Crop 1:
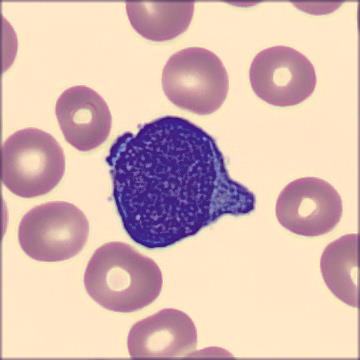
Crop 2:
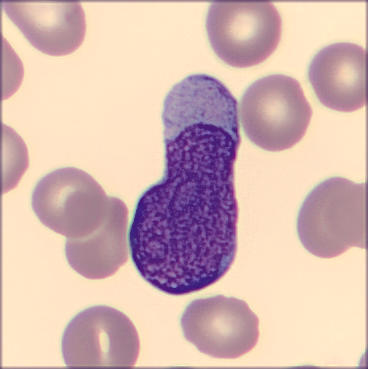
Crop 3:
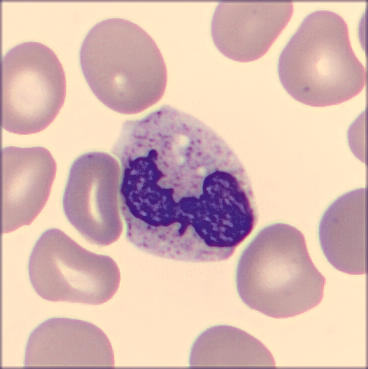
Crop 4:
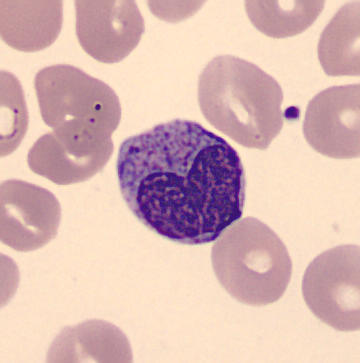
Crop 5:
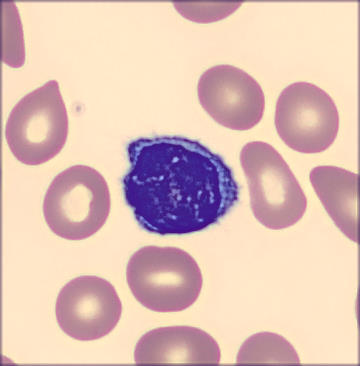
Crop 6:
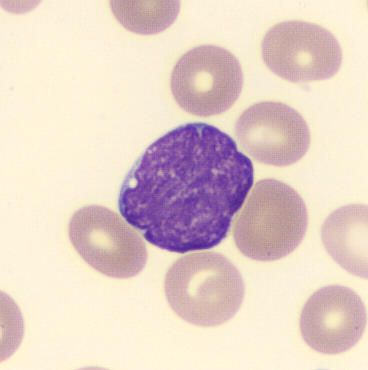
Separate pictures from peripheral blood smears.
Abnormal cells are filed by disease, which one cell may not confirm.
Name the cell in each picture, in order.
Crop 1: acute promyelocytic leukemia (AML-M3) cell
Crop 2: myeloblast
Crop 3: neutrophil
Crop 4: metamyelocyte
Crop 5: lymphocyte
Crop 6: mantle cell lymphoma cell